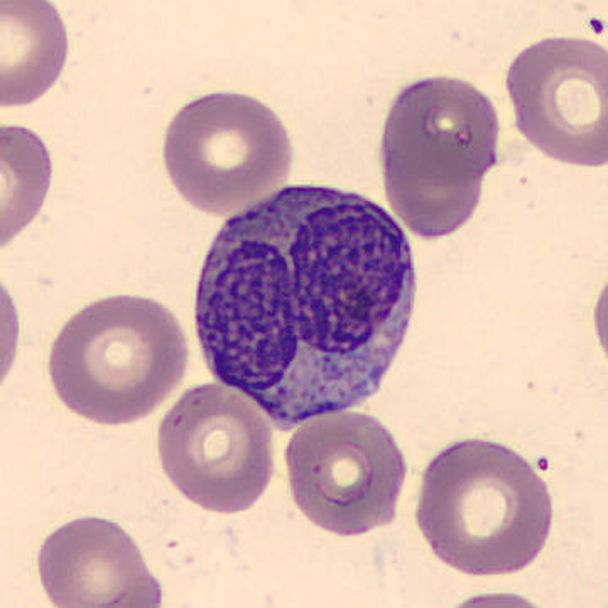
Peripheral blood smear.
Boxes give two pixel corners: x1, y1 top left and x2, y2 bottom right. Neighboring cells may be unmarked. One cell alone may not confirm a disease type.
Monocyte: x1=190 y1=183 x2=423 y2=431